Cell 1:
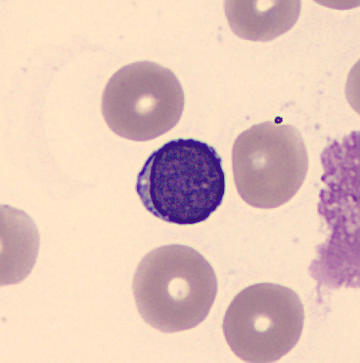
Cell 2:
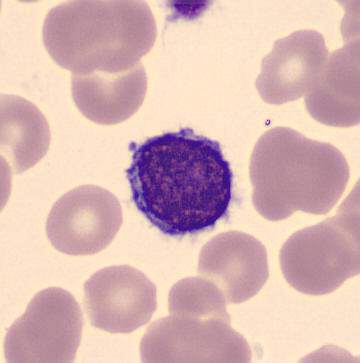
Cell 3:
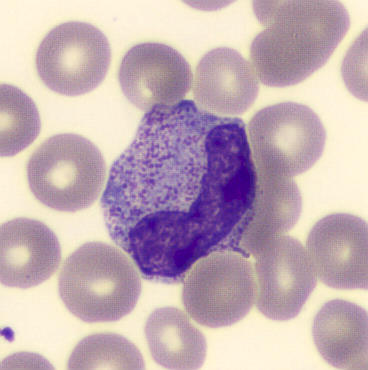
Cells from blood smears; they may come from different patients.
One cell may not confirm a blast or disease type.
Cell 1: chronic lymphocytic leukemia cell
Cell 2: marginal zone lymphoma cell
Cell 3: metamyelocyte